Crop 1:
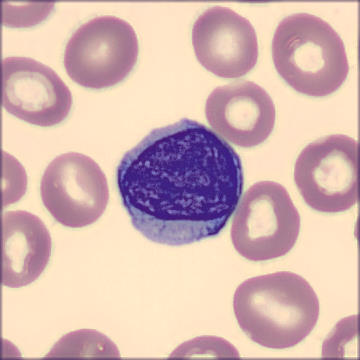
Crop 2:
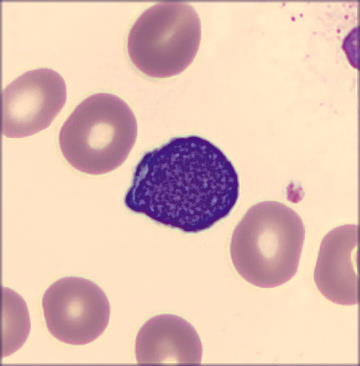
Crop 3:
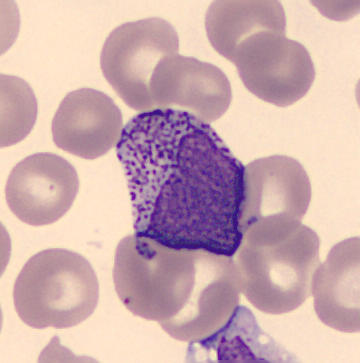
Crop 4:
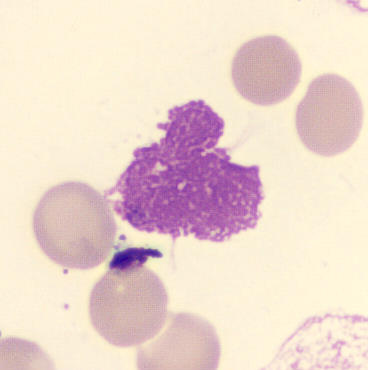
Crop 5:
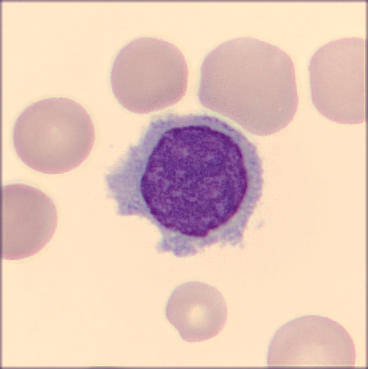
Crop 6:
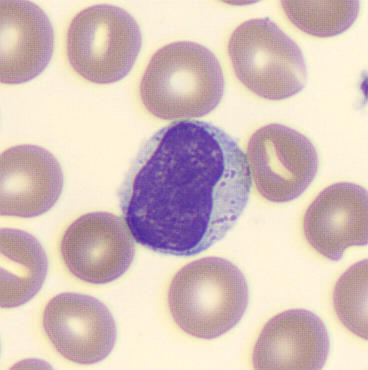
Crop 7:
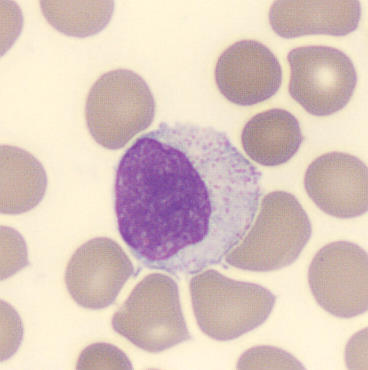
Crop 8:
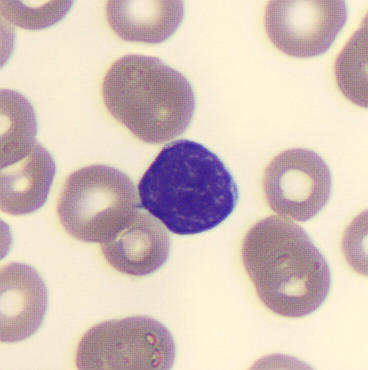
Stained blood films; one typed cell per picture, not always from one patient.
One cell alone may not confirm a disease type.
Crop 1: mantle cell lymphoma cell
Crop 2: lymphoblast
Crop 3: myelocyte
Crop 4: lysed cell
Crop 5: marginal zone lymphoma cell
Crop 6: large granular lymphocyte
Crop 7: large granular lymphocyte
Crop 8: lymphoblast